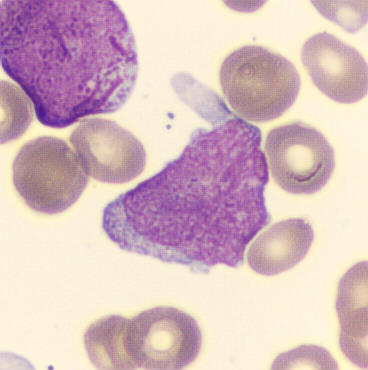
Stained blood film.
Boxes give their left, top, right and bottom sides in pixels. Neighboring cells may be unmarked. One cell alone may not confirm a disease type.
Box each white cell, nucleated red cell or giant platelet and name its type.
Acute promyelocytic leukemia (AML-M3) cell: left=0, top=0, right=140, bottom=129
Acute promyelocytic leukemia (AML-M3) cell: left=99, top=115, right=272, bottom=278